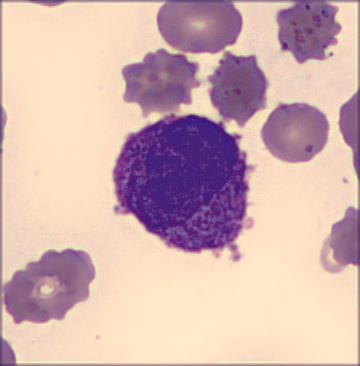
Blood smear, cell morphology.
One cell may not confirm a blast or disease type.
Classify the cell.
This is an acute promyelocytic leukemia (AML-M3) cell.